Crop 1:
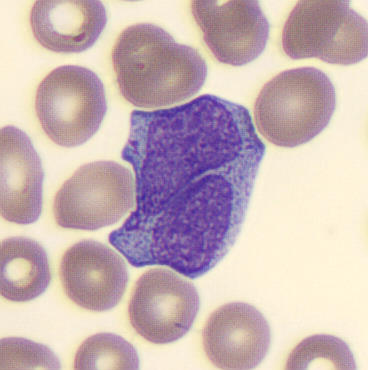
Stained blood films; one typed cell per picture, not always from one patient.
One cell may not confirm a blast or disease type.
Myeloblast.
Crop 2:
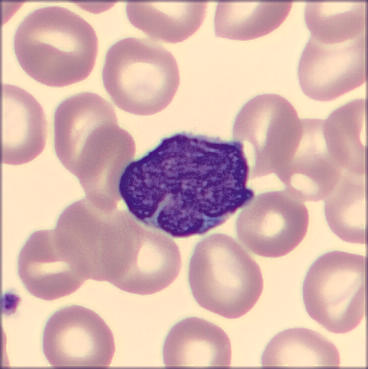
Lymphoblast.
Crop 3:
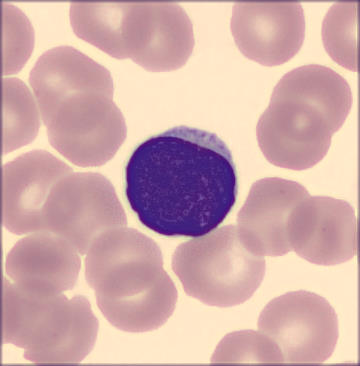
Sézary cell.
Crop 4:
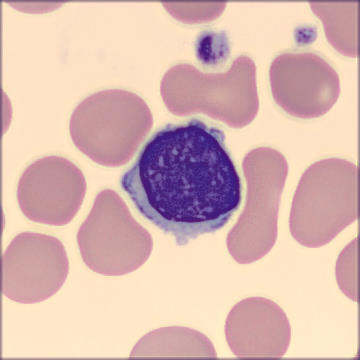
Chronic lymphocytic leukemia cell.
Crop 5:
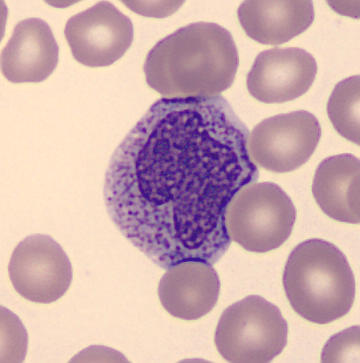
Metamyelocyte.
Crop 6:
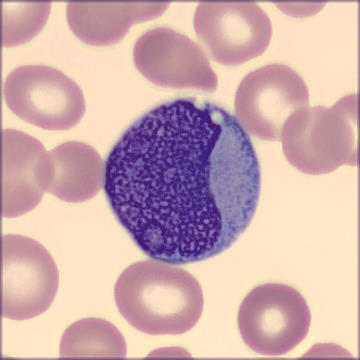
Myeloblast.